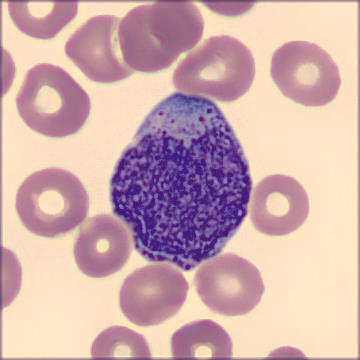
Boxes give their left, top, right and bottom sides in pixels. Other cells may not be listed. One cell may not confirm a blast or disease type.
Peripheral blood smear.
Acute promyelocytic leukemia (AML-M3) cell: left=107, top=93, right=255, bottom=271